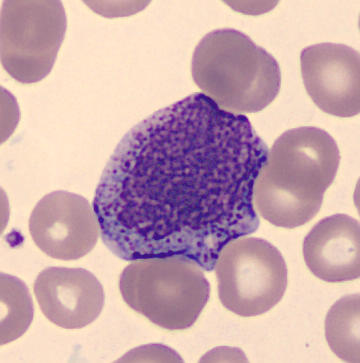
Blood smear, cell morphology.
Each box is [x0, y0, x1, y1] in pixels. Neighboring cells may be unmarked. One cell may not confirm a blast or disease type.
[91, 92, 264, 274]: promyelocyte